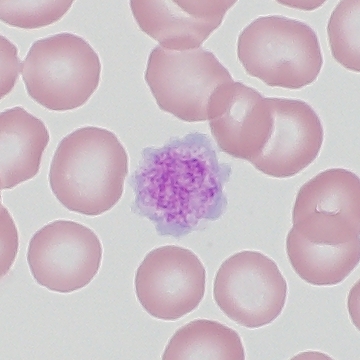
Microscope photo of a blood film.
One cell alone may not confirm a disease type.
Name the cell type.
The cell is a giant platelet.